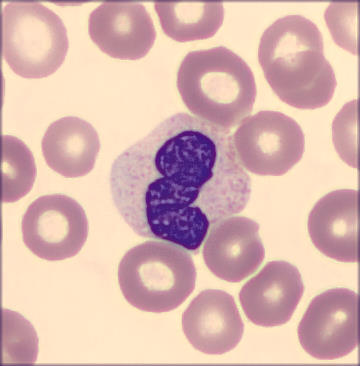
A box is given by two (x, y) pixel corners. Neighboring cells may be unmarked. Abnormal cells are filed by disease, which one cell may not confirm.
Peripheral blood smear.
Neutrophil: (109, 110)-(248, 252)